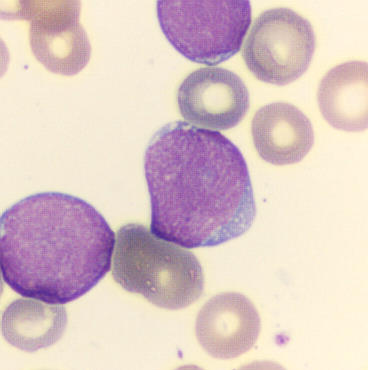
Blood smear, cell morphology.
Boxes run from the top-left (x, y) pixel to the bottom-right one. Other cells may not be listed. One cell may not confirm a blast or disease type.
Lymphoblast: (1, 189) to (116, 306)
Lymphoblast: (141, 119) to (258, 250)